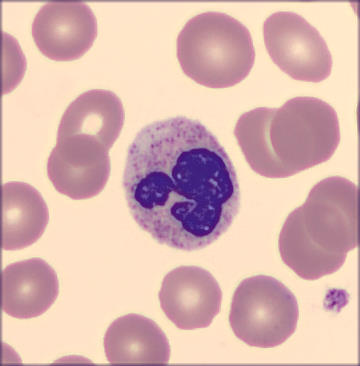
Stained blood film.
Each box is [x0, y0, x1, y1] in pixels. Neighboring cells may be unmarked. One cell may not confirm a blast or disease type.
[122, 116, 240, 253]: neutrophil